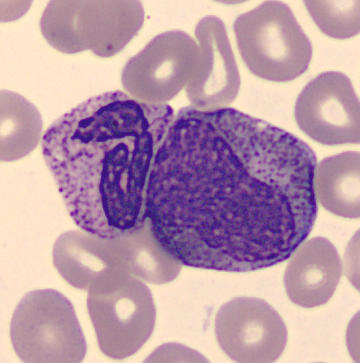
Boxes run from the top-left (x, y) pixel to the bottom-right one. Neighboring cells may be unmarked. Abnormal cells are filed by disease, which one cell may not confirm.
Microscope photo of a blood film.
Promyelocyte: (142, 102) to (318, 272)